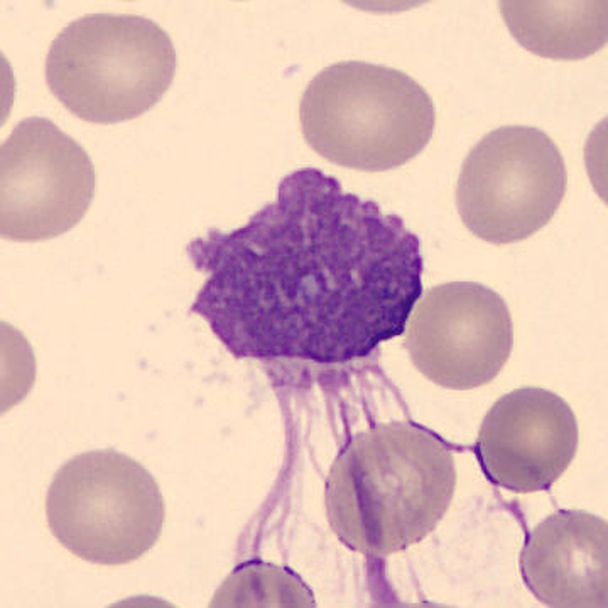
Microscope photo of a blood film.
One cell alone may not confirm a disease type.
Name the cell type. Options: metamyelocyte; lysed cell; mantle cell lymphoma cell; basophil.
Lysed cell.